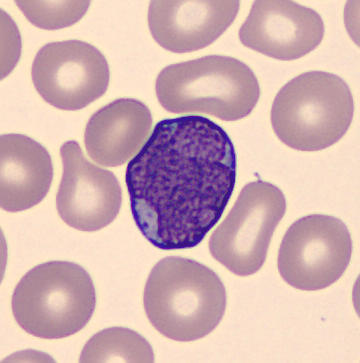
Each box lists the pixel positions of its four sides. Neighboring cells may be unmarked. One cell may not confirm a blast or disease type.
Peripheral blood smear.
Lymphoblast: left=124, top=114, right=239, bottom=251